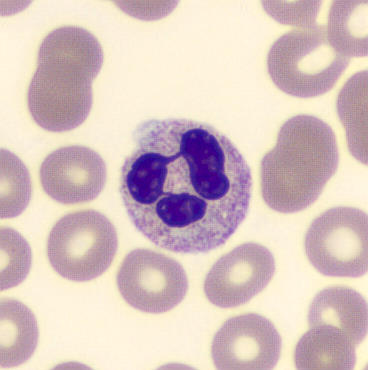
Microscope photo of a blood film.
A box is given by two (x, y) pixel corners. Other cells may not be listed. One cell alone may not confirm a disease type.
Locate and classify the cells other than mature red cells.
Neutrophil: (118, 115)-(255, 256)